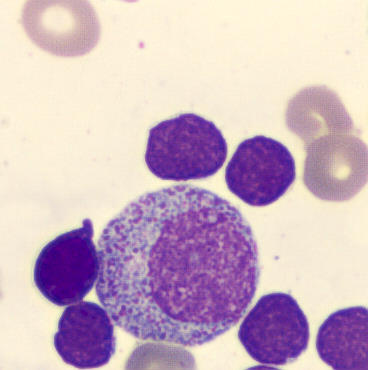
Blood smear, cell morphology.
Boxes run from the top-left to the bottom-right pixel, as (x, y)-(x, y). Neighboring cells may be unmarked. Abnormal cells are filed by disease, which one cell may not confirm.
Follicular lymphoma cell: (30, 221)-(101, 306)
Follicular lymphoma cell: (50, 302)-(118, 368)
Follicular lymphoma cell: (94, 182)-(261, 347)
Follicular lymphoma cell: (142, 108)-(227, 183)
Follicular lymphoma cell: (224, 134)-(297, 206)
Follicular lymphoma cell: (237, 290)-(313, 366)
Follicular lymphoma cell: (312, 304)-(368, 369)
7 cells are marked: follicular lymphoma cell (7).